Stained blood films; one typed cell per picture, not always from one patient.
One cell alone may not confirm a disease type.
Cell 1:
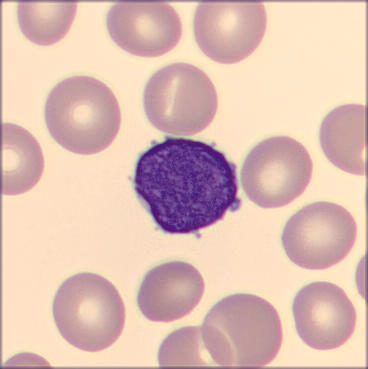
Follicular lymphoma cell.
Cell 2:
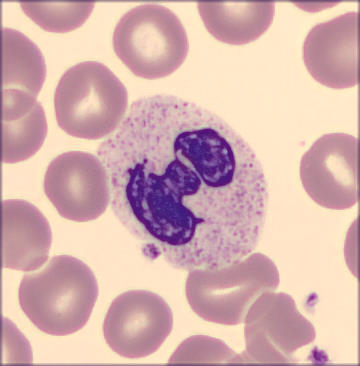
Neutrophil.
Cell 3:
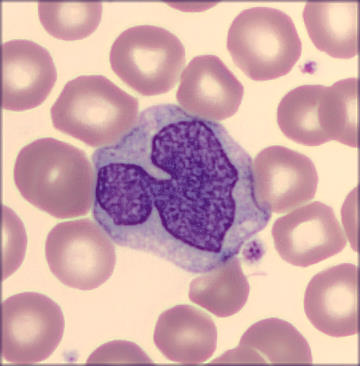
Monocyte.
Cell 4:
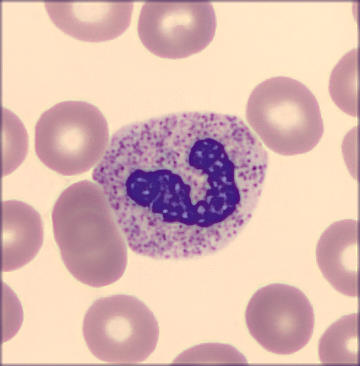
Neutrophil.
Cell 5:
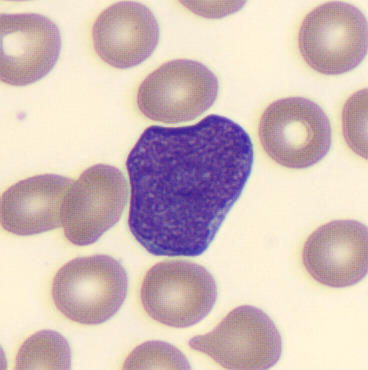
Myeloblast.
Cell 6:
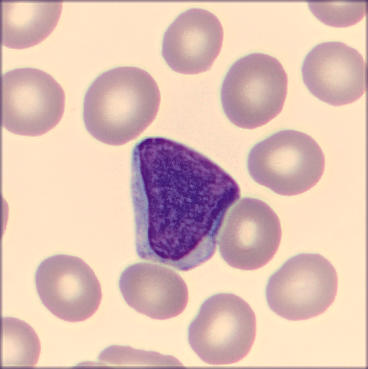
Chronic lymphocytic leukemia cell.
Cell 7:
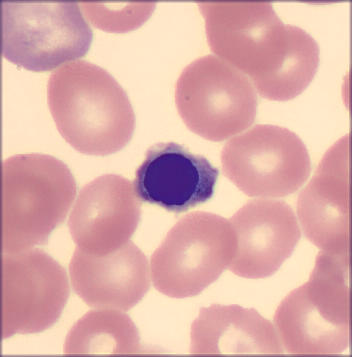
Erythroblast.
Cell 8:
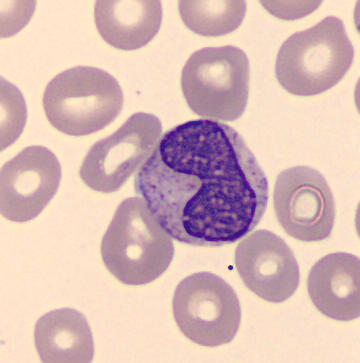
Metamyelocyte.